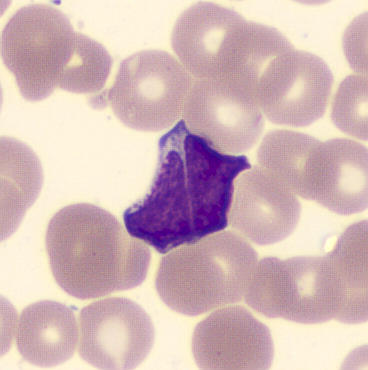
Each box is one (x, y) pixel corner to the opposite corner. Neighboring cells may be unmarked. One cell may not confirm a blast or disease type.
Microscope photo of a blood film.
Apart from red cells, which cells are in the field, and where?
Follicular lymphoma cell: (123, 121) to (245, 253)